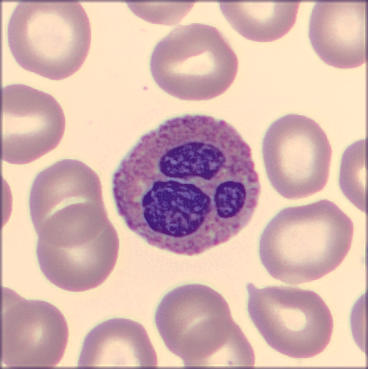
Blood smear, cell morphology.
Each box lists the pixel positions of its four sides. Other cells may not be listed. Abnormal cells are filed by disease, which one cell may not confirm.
left=110, top=113, right=261, bottom=259: eosinophil